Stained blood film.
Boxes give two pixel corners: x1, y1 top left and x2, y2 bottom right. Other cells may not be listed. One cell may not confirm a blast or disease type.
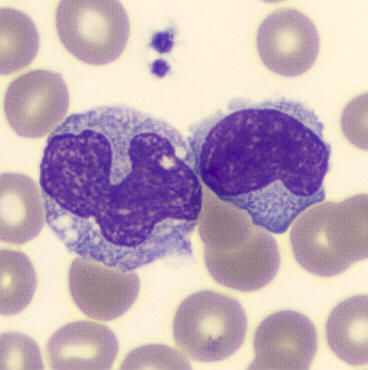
Monocyte: x1=36 y1=102 x2=204 y2=273
Lymphocyte: x1=188 y1=93 x2=319 y2=233